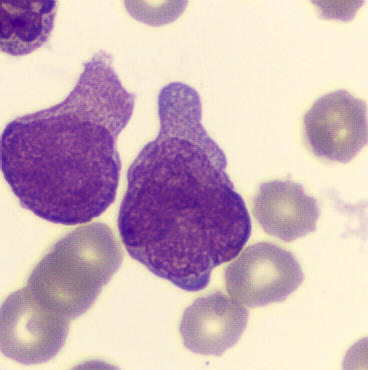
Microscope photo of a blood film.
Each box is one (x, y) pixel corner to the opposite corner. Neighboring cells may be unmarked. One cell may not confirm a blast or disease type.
Acute promyelocytic leukemia (AML-M3) cell: (4, 34) to (137, 229)
Acute promyelocytic leukemia (AML-M3) cell: (114, 82) to (252, 250)